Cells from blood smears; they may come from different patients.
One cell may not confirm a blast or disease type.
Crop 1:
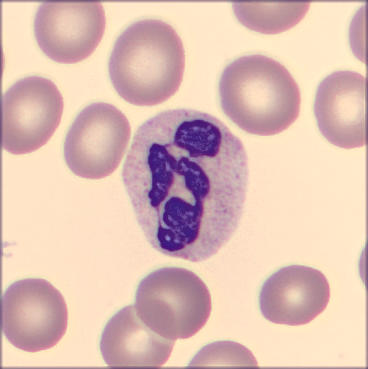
Neutrophil.
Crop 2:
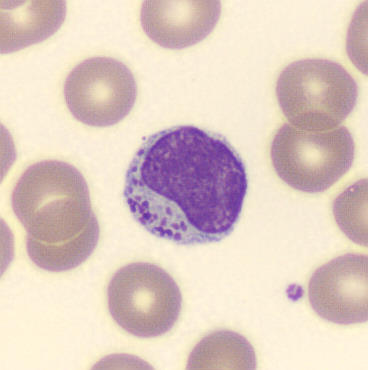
Large granular lymphocyte.
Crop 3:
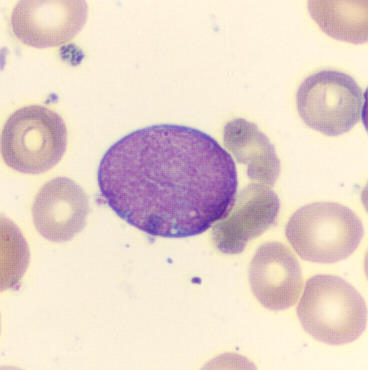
Lymphoblast.
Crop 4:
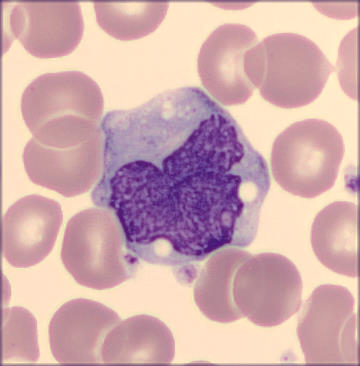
Monocyte.